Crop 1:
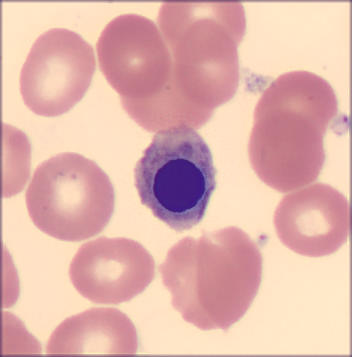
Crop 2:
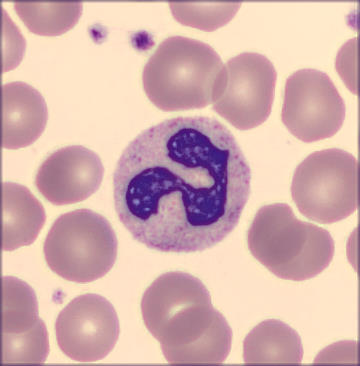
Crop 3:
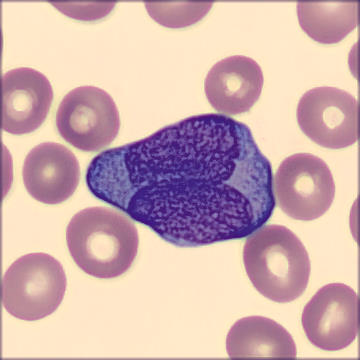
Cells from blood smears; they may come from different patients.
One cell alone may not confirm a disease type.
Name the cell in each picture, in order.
Crop 1: erythroblast
Crop 2: neutrophil
Crop 3: acute promyelocytic leukemia (AML-M3) cell